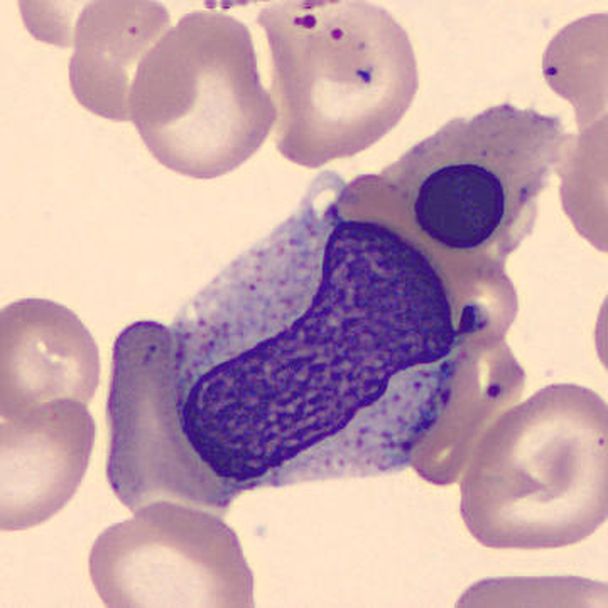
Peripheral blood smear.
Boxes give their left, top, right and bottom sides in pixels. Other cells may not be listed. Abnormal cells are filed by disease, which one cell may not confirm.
Erythroblast: left=385, top=102, right=567, bottom=266